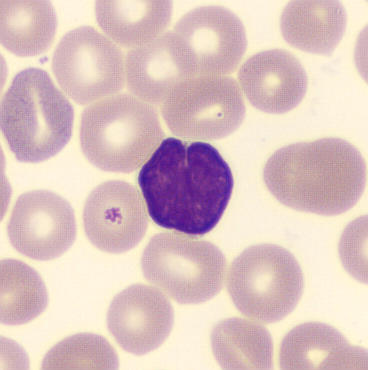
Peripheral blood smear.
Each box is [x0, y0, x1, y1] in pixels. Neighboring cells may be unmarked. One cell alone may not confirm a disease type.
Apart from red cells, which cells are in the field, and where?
Follicular lymphoma cell: [137, 135, 235, 237]